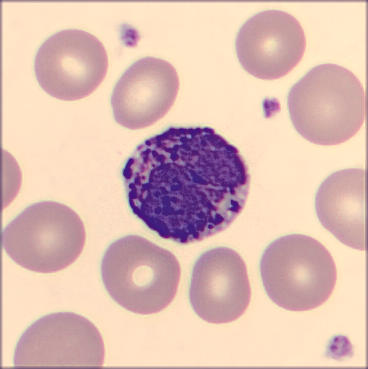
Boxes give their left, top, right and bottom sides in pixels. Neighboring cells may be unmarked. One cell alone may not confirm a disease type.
Stained blood film.
Basophil: left=120, top=123, right=250, bottom=245